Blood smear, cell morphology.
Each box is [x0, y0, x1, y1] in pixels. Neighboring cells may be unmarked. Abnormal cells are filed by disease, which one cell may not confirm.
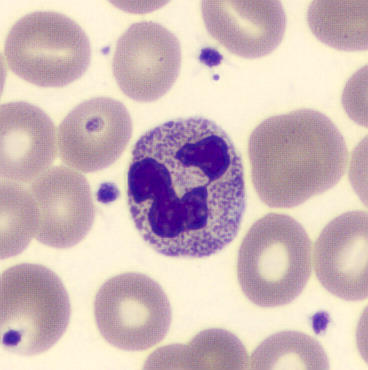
[125, 114, 250, 262]: neutrophil